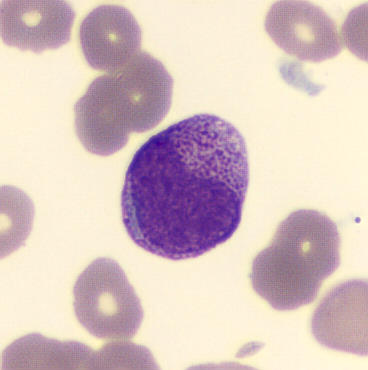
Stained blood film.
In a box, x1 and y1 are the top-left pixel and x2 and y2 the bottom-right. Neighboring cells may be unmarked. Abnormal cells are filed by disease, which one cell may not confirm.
x1=119 y1=112 x2=254 y2=262: acute promyelocytic leukemia (AML-M3) cell